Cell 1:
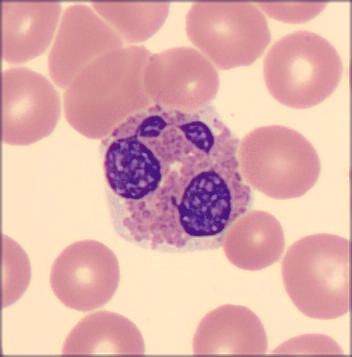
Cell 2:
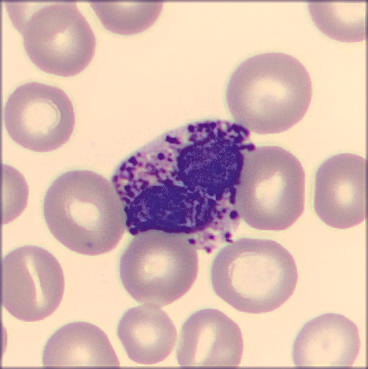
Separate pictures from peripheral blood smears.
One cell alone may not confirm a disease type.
Cell 1: eosinophil
Cell 2: basophil